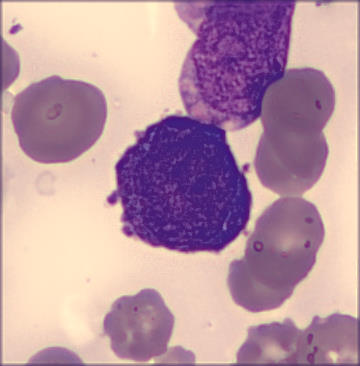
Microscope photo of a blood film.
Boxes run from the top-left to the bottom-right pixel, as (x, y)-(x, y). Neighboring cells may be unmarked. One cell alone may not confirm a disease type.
Acute promyelocytic leukemia (AML-M3) cell: (111, 113)-(253, 257)
Large granular lymphocyte: (167, 0)-(293, 117)